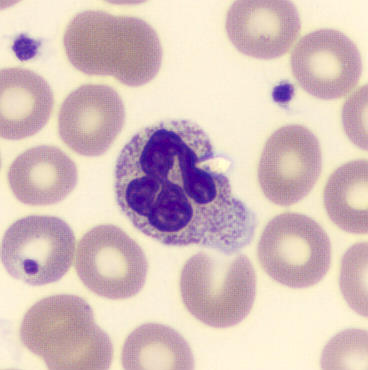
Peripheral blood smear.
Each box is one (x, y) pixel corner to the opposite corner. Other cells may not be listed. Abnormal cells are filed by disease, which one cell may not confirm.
Neutrophil: (113, 115) to (248, 252)